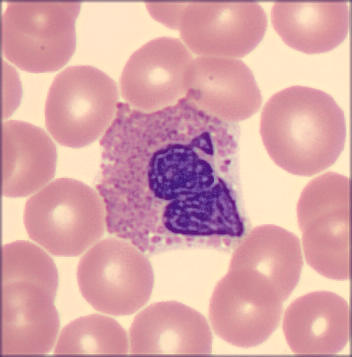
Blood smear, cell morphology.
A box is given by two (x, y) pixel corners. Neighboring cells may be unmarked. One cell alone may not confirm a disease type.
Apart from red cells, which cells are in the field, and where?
Eosinophil: (95, 98)-(247, 257)